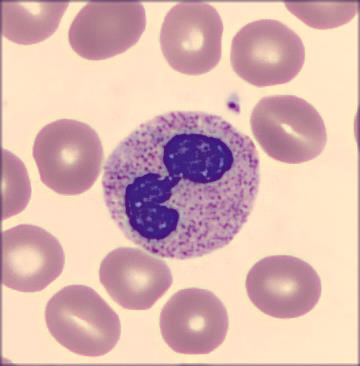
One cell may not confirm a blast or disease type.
Stained blood film.
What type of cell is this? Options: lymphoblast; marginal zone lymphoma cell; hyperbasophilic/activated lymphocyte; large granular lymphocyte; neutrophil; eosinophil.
Neutrophil.